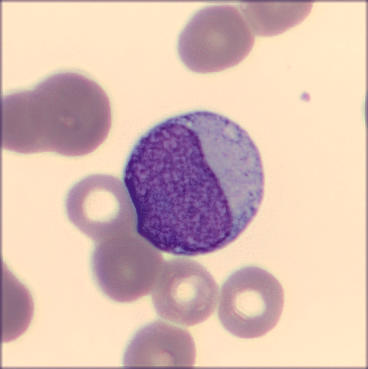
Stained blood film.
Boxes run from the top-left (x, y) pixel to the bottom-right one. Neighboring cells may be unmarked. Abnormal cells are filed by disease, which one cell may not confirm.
(120, 106) to (267, 259): myeloblast